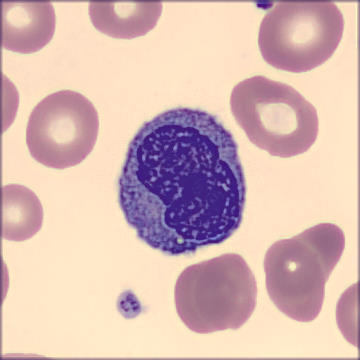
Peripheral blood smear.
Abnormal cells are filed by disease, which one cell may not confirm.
Cell type: monocyte.